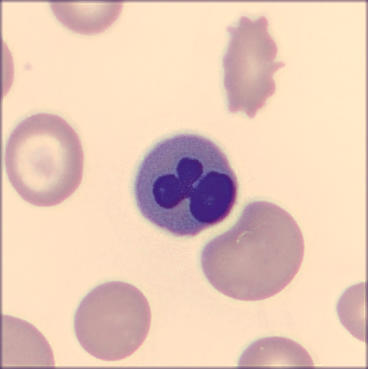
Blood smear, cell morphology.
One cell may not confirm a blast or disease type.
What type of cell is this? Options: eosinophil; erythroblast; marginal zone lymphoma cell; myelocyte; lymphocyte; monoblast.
The cell is an erythroblast.